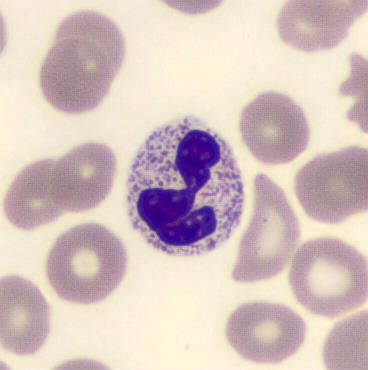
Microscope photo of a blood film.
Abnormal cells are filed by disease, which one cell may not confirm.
Neutrophil.